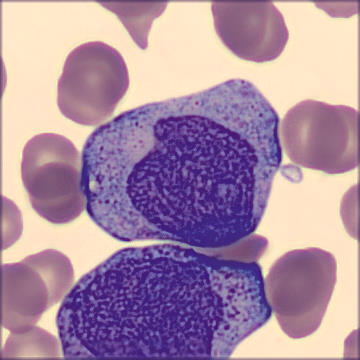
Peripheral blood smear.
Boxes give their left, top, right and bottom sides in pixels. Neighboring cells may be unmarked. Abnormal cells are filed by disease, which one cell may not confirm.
left=80, top=79, right=279, bottom=259: acute promyelocytic leukemia (AML-M3) cell